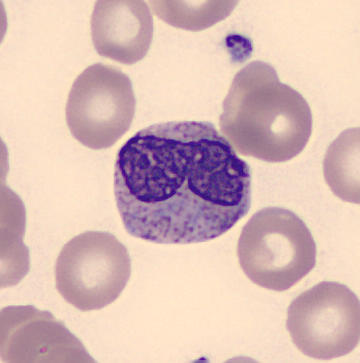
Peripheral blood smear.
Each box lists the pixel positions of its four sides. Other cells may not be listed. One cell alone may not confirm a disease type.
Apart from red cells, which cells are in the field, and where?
Metamyelocyte: left=111, top=117, right=253, bottom=248